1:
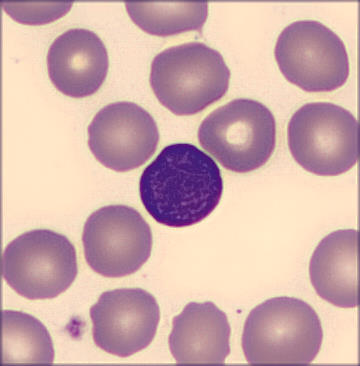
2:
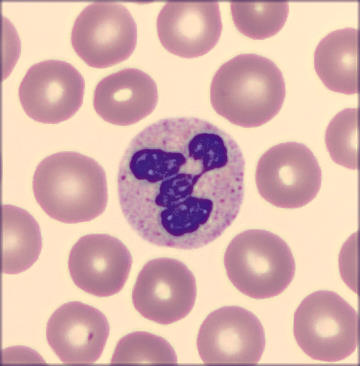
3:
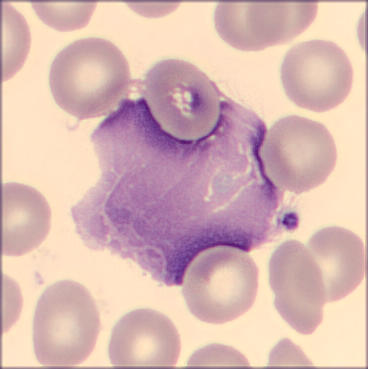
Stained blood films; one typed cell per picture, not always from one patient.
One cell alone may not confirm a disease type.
1: follicular lymphoma cell
2: neutrophil
3: lysed cell